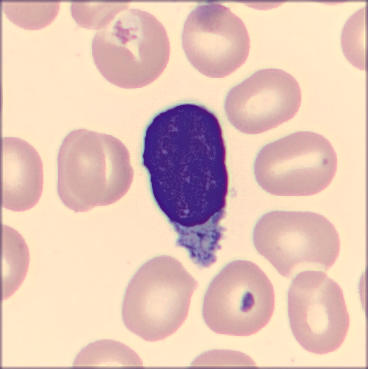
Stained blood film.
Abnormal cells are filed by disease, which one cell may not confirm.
The cell is a Sézary cell.